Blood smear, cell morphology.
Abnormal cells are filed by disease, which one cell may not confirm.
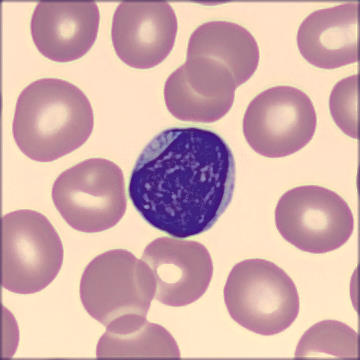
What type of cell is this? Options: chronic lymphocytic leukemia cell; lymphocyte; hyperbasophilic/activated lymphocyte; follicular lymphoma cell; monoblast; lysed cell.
Chronic lymphocytic leukemia cell.